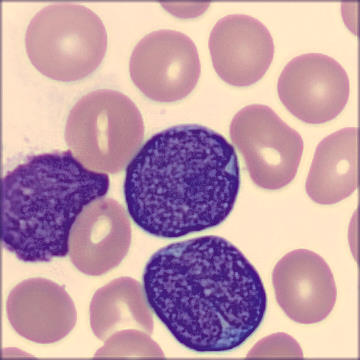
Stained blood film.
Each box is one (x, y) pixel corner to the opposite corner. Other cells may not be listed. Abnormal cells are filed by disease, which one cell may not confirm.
Lysed cell: (0, 147) to (113, 254)
Undifferentiated blast: (123, 121) to (242, 240)
Undifferentiated blast: (141, 232) to (268, 355)
3 cells are marked: undifferentiated blast (2) and lysed cell (1).